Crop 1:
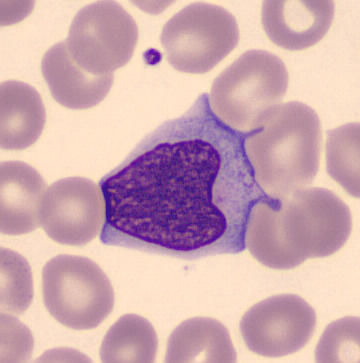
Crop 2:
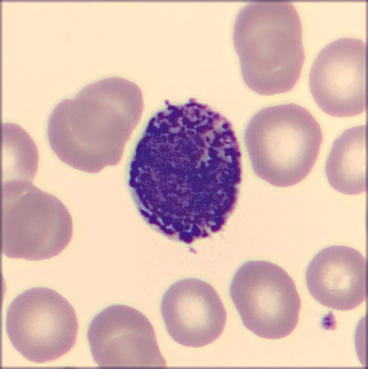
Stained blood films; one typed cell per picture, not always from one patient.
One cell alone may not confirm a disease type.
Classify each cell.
Crop 1: hyperbasophilic/activated lymphocyte
Crop 2: basophil